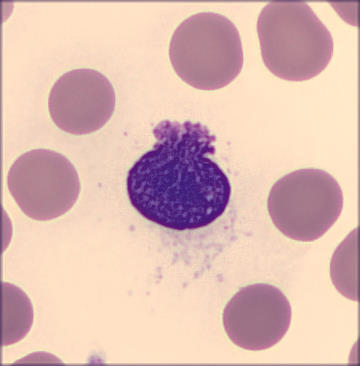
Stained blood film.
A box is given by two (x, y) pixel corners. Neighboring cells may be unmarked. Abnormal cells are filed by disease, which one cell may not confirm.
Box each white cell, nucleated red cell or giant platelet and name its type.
Lysed cell: (124, 118)-(234, 261)